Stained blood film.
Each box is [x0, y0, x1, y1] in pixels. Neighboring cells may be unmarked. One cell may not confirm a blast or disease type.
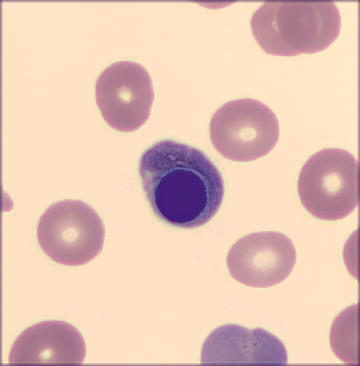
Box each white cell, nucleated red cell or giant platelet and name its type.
Erythroblast: [136, 139, 225, 228]